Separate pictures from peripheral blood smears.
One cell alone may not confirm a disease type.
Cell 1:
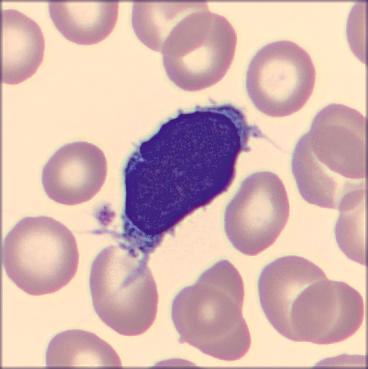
Sézary cell.
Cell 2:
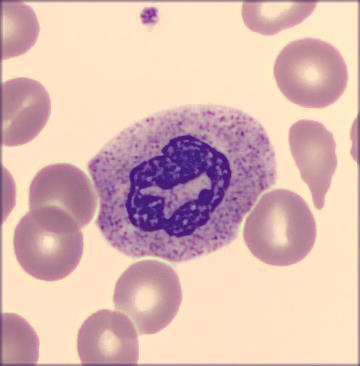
Neutrophil.
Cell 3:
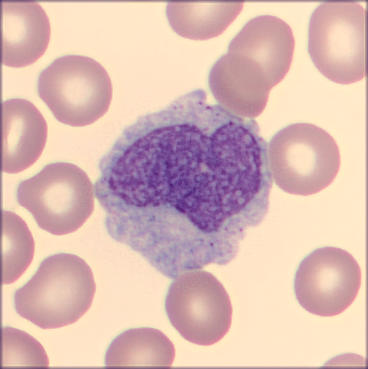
Monocyte.
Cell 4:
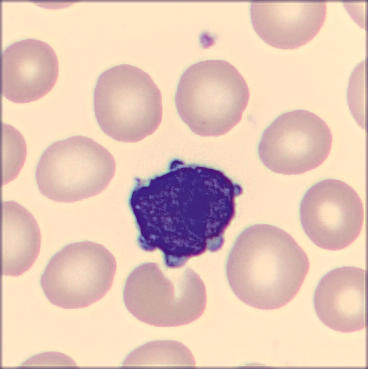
Sézary cell.